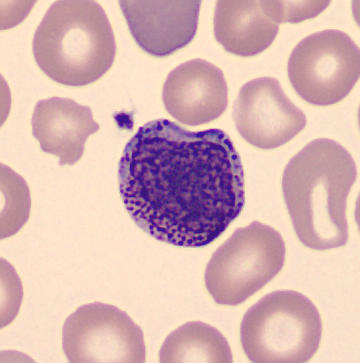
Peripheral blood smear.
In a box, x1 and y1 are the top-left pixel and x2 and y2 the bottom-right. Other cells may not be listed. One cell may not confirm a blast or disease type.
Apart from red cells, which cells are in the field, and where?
Myelocyte: x1=116 y1=117 x2=247 y2=249